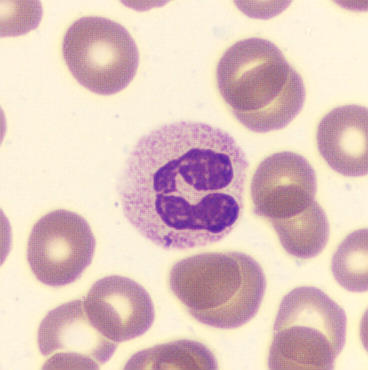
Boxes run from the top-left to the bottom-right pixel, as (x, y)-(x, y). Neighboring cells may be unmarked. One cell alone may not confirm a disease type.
Blood smear, cell morphology.
Neutrophil: (116, 118)-(250, 253)